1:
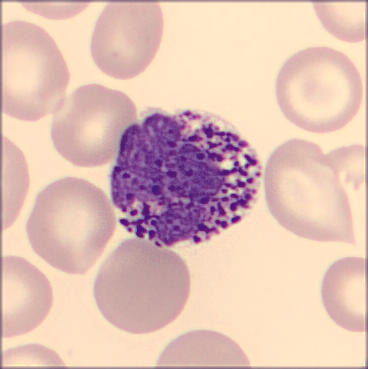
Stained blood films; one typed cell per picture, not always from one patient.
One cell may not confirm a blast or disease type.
Basophil.
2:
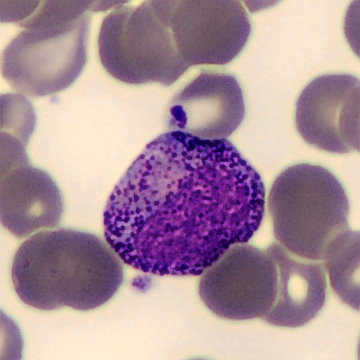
Promyelocyte.